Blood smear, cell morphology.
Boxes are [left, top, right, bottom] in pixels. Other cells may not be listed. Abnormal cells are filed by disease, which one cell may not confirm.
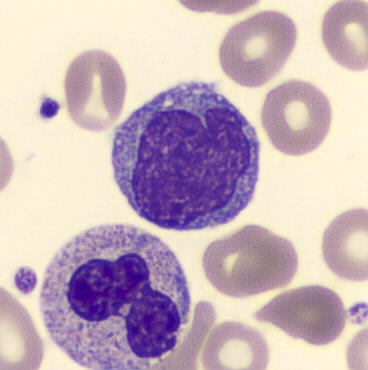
[109, 79, 263, 233]: monocyte